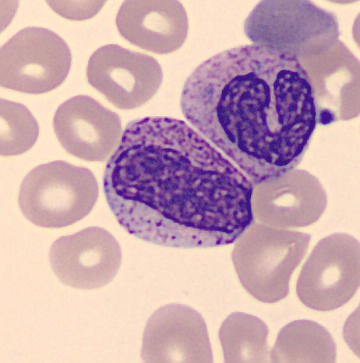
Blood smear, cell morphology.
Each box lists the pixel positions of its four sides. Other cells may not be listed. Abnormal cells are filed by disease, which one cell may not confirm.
left=99, top=114, right=253, bottom=250: myelocyte